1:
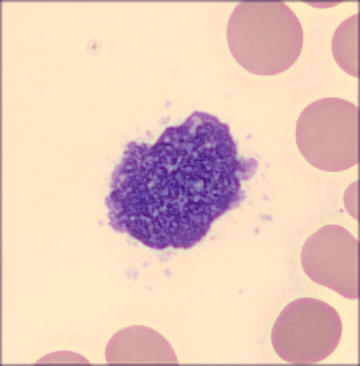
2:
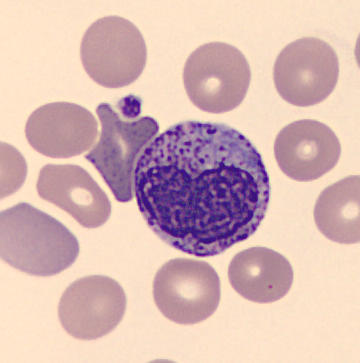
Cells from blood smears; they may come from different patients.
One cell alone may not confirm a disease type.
1: lysed cell
2: metamyelocyte